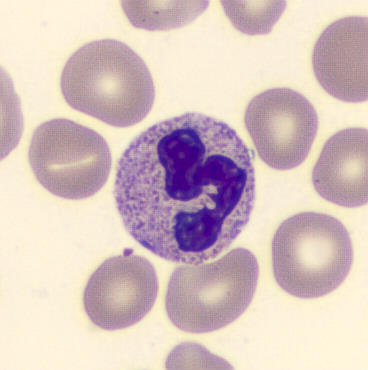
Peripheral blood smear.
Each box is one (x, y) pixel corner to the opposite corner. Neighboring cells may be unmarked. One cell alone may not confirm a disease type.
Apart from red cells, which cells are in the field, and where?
Neutrophil: (113, 109) to (259, 266)